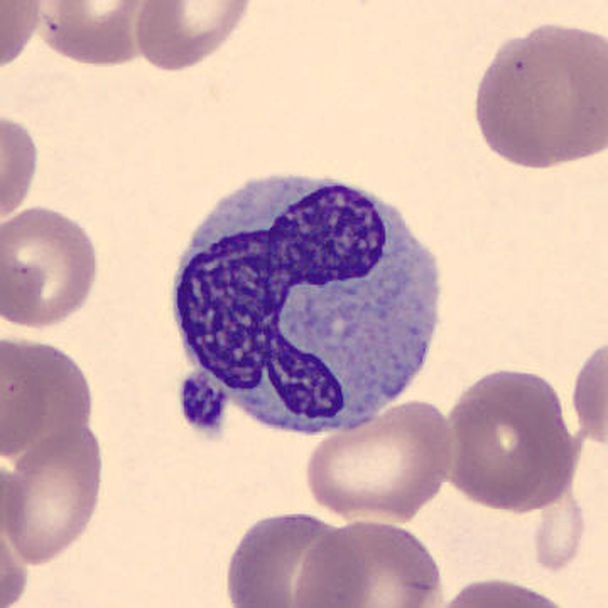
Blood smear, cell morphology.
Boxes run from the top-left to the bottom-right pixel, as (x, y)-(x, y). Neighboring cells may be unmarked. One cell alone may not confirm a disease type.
Monocyte: (173, 170)-(442, 435)